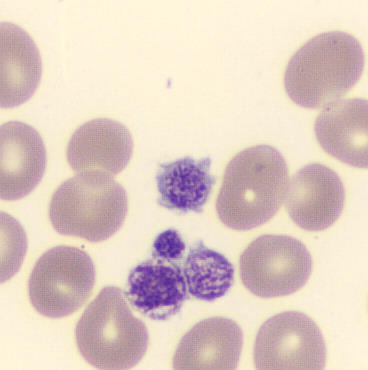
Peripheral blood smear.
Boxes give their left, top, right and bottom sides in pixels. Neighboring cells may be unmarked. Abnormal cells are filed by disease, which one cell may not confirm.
left=147, top=137, right=214, bottom=227: giant platelet